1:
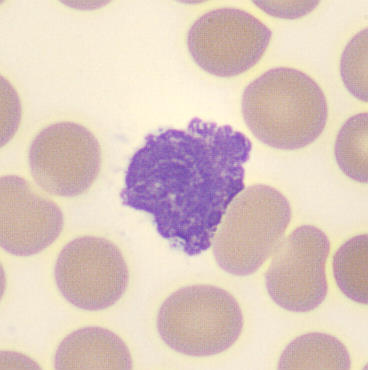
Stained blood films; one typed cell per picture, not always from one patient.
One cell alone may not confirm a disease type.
Lysed cell.
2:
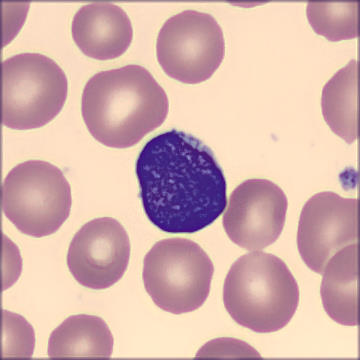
Lymphoblast.
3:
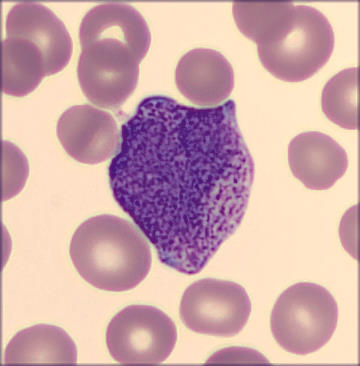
Myelocyte.